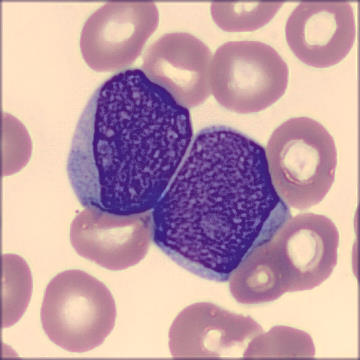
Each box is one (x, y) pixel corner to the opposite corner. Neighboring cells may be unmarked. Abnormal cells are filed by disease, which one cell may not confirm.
Blood smear, cell morphology.
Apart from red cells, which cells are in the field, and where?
Undifferentiated blast: (66, 69) to (194, 221)
Undifferentiated blast: (149, 124) to (288, 283)